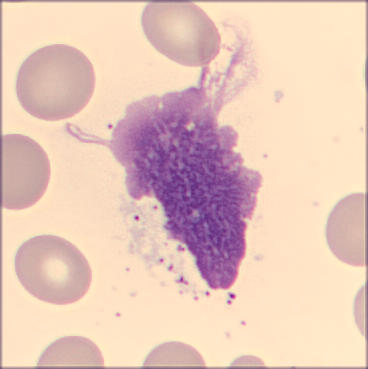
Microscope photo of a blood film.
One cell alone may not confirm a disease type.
Lysed cell.